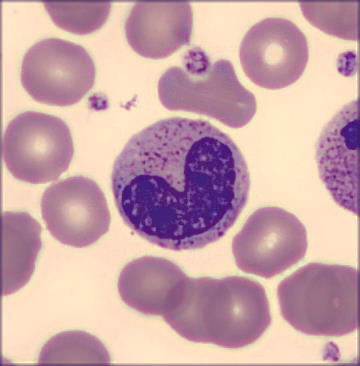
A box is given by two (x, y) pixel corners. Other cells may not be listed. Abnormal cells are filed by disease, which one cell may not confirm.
Peripheral blood smear.
Metamyelocyte: (88, 87)-(240, 255)
Neutrophil: (294, 95)-(360, 237)